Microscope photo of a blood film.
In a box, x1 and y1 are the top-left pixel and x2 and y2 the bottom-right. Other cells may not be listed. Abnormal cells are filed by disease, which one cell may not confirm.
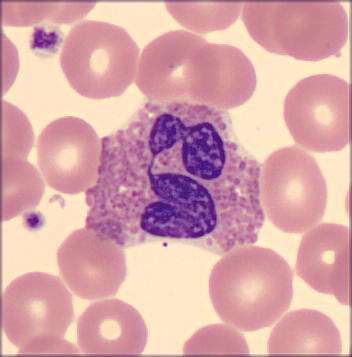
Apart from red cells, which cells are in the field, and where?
Eosinophil: x1=84 y1=95 x2=262 y2=258